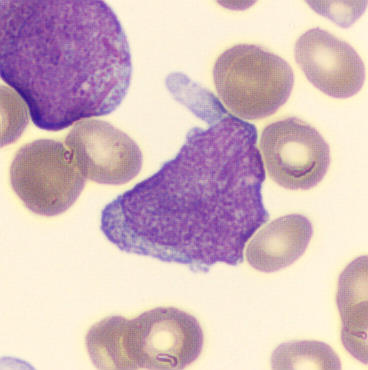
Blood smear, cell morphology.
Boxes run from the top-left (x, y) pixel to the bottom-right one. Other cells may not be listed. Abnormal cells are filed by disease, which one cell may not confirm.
Acute promyelocytic leukemia (AML-M3) cell: (6, 0) to (132, 140)
Acute promyelocytic leukemia (AML-M3) cell: (97, 112) to (270, 277)